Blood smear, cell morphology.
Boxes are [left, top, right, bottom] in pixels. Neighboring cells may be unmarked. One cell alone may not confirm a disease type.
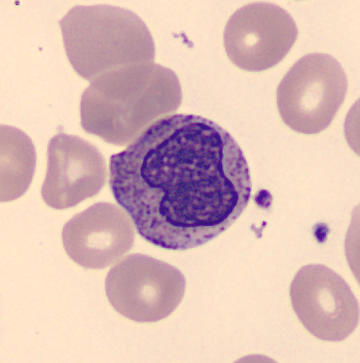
[108, 112, 253, 252]: metamyelocyte